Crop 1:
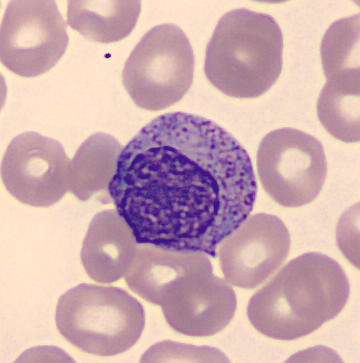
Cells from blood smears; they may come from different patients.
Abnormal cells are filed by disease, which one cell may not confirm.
Myelocyte.
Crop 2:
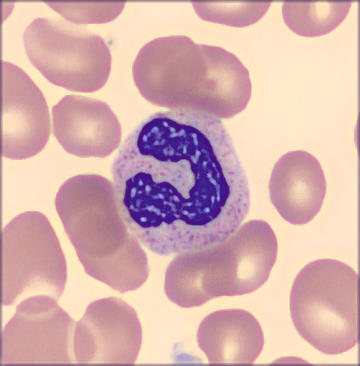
Neutrophil.
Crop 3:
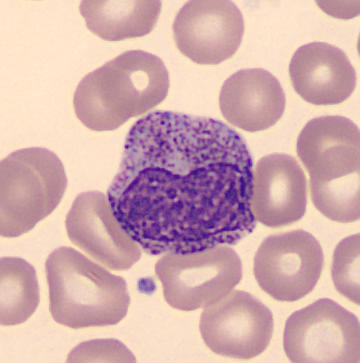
Metamyelocyte.